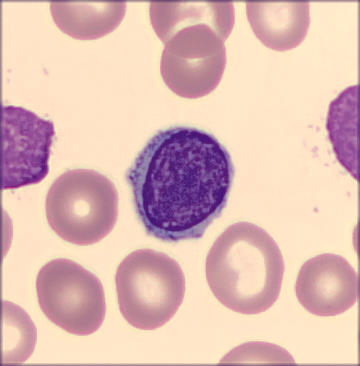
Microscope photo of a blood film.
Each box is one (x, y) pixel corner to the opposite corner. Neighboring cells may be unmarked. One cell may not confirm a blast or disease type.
Chronic lymphocytic leukemia cell: (126, 123) to (235, 243)
Chronic lymphocytic leukemia cell: (323, 80) to (358, 188)